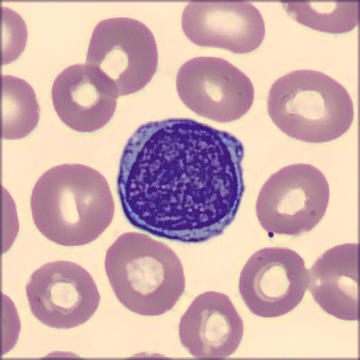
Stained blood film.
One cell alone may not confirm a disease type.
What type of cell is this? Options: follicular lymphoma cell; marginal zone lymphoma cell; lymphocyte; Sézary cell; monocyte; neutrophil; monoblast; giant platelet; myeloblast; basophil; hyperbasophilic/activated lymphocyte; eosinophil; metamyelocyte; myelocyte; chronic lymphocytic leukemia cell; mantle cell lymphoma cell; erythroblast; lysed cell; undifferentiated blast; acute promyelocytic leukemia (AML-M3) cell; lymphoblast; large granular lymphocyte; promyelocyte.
Mantle cell lymphoma cell.